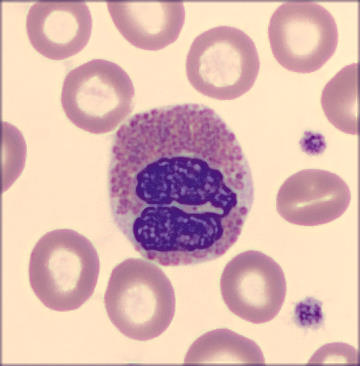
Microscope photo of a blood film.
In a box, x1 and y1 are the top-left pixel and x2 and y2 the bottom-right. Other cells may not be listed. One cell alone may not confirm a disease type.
Eosinophil: x1=104 y1=102 x2=254 y2=268